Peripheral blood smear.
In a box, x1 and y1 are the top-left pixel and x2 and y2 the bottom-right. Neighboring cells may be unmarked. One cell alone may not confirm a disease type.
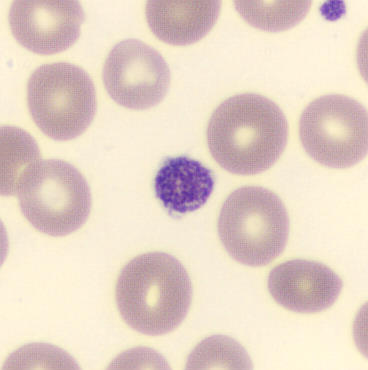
Giant platelet: x1=134 y1=137 x2=221 y2=226